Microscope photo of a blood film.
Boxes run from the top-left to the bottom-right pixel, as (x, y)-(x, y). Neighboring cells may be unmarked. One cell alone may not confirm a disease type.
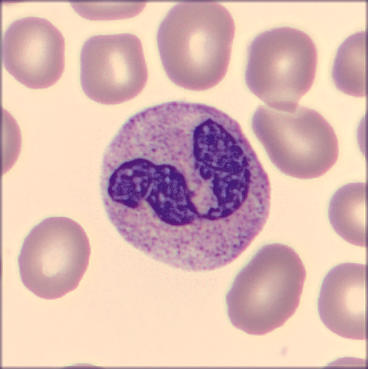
(97, 99)-(272, 274): neutrophil